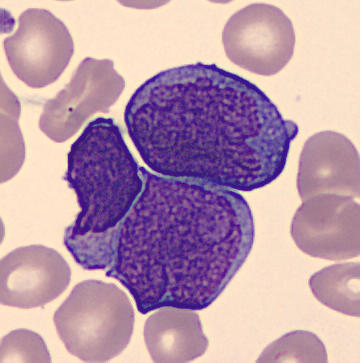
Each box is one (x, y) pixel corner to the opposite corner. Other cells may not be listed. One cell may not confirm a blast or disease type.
Peripheral blood smear.
Myeloblast: (102, 176) to (306, 363)
Myeloblast: (123, 61) to (295, 195)